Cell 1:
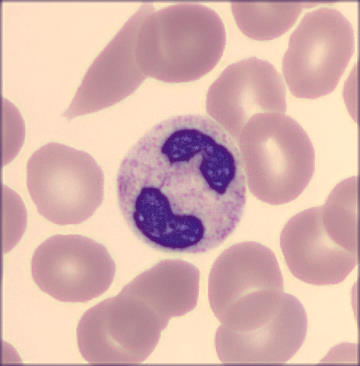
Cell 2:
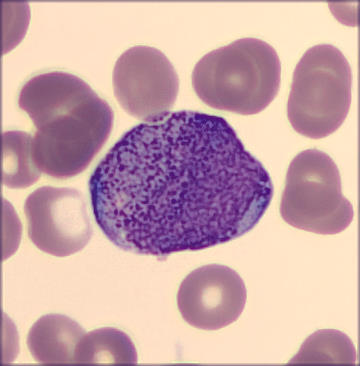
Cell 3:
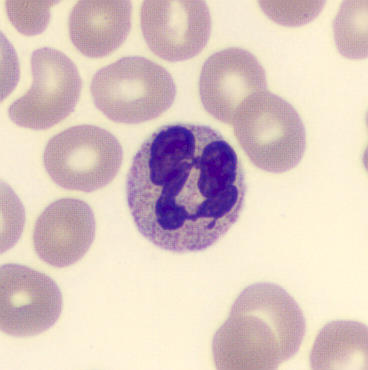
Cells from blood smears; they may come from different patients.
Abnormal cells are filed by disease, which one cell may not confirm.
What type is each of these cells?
Cell 1: neutrophil
Cell 2: promyelocyte
Cell 3: neutrophil